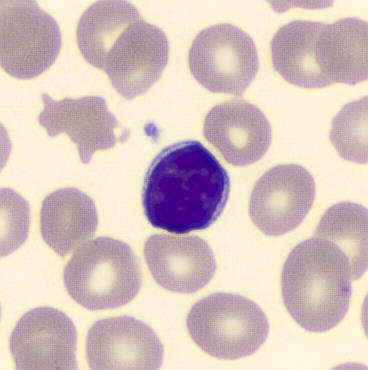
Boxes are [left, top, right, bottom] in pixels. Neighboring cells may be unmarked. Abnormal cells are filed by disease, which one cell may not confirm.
Microscope photo of a blood film.
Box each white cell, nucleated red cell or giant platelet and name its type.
Chronic lymphocytic leukemia cell: [140, 137, 231, 234]